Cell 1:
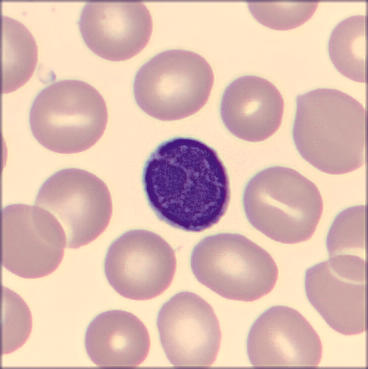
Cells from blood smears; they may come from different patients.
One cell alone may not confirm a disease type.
Chronic lymphocytic leukemia cell.
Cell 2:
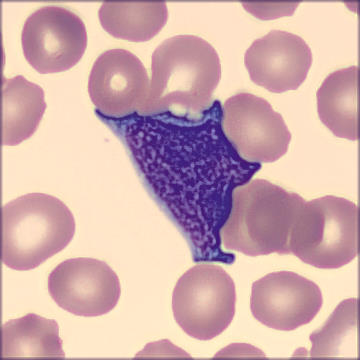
Lymphoblast.
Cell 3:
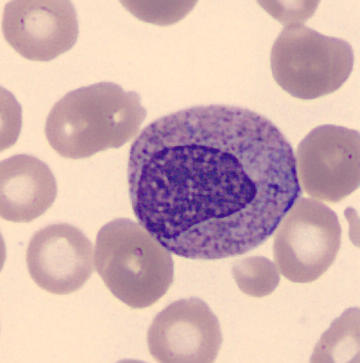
Myelocyte.